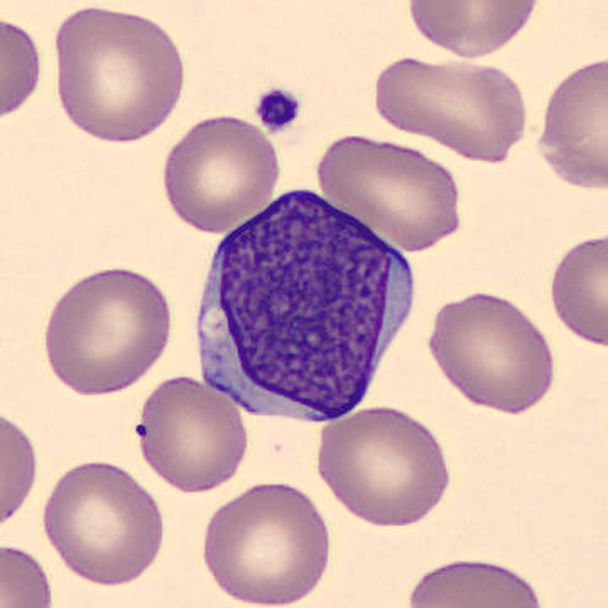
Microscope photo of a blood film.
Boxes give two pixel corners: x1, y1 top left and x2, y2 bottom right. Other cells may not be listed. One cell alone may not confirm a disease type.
Undifferentiated blast: x1=193 y1=189 x2=418 y2=424